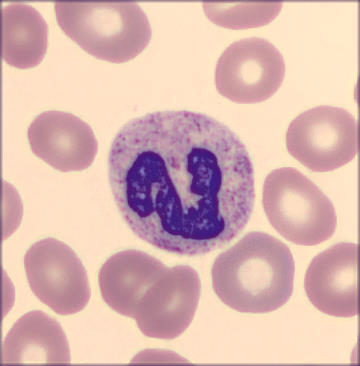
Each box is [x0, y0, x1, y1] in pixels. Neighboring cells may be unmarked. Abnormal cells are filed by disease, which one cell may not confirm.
Peripheral blood smear.
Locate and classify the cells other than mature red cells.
Neutrophil: [107, 106, 255, 256]